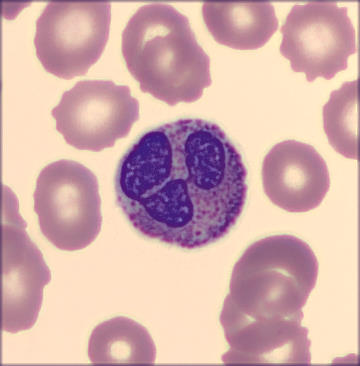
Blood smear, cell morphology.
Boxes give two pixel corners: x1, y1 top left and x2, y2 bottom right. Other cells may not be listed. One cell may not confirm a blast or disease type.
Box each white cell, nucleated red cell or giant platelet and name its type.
Eosinophil: x1=112 y1=116 x2=250 y2=251